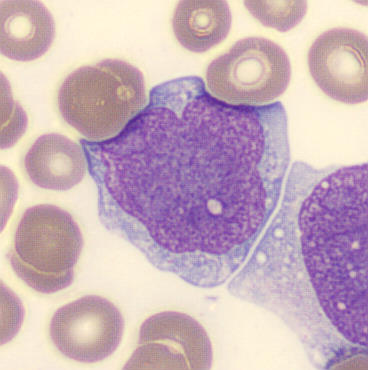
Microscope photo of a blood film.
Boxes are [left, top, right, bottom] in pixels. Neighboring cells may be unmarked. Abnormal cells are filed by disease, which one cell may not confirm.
[83, 73, 292, 293]: myeloblast